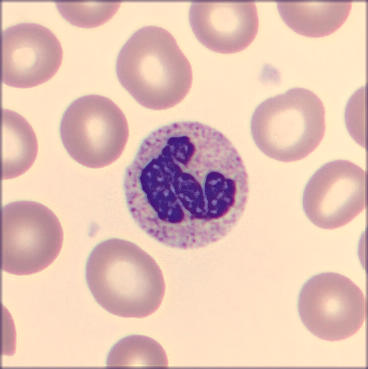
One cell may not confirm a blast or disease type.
Stained blood film.
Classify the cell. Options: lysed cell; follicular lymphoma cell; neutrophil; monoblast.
Neutrophil.